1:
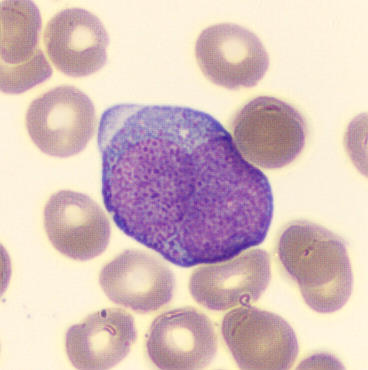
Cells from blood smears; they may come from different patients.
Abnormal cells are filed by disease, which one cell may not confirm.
Acute promyelocytic leukemia (AML-M3) cell.
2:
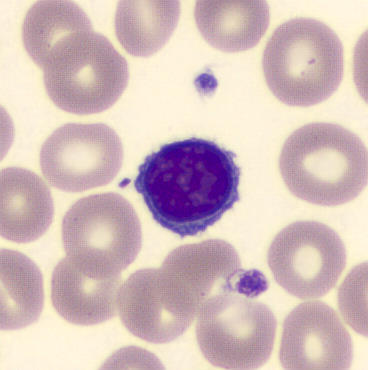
Lymphocyte.
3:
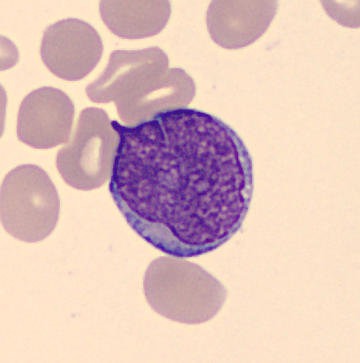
Lymphoblast.
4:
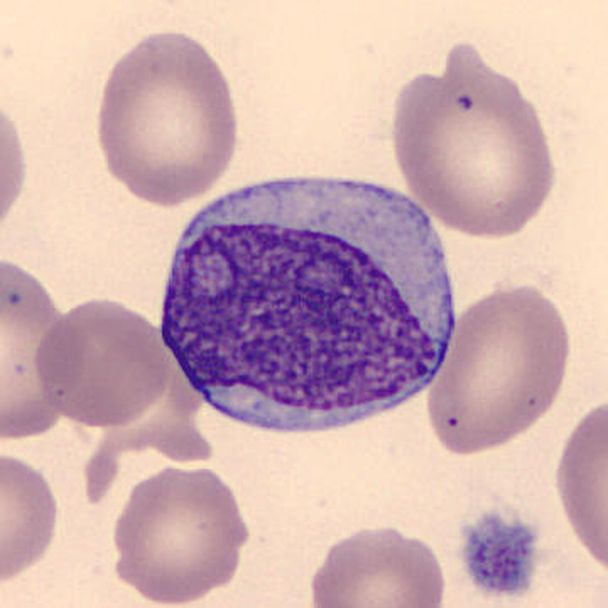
Myeloblast.